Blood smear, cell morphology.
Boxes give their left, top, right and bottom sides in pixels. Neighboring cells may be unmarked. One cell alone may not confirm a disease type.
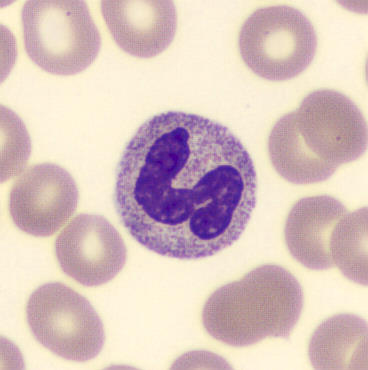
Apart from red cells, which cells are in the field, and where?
Neutrophil: left=113, top=106, right=259, bottom=261